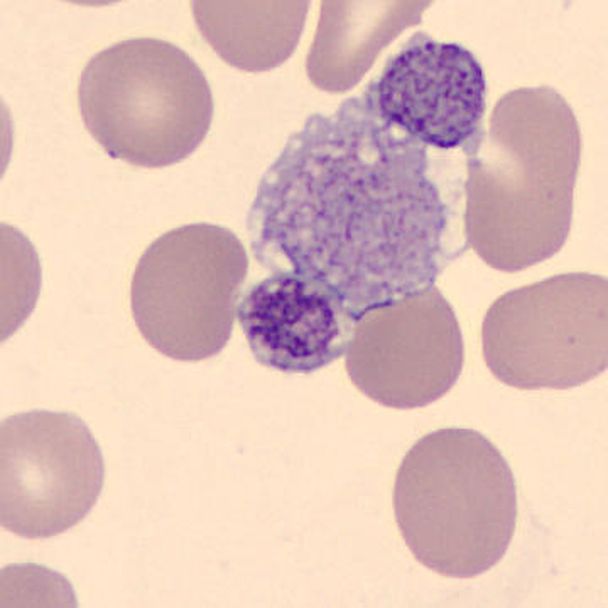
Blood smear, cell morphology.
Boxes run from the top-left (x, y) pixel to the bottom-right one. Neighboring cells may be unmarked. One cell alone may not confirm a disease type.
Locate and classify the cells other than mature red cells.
Giant platelet: (235, 268) to (347, 377)
Giant platelet: (378, 36) to (482, 132)